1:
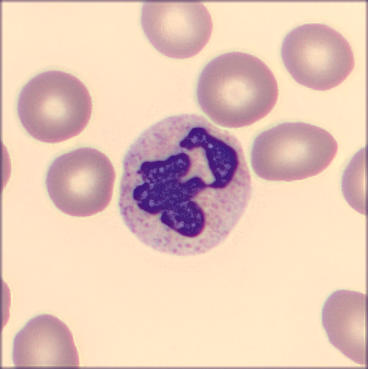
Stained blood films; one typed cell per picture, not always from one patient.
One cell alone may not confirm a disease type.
Neutrophil.
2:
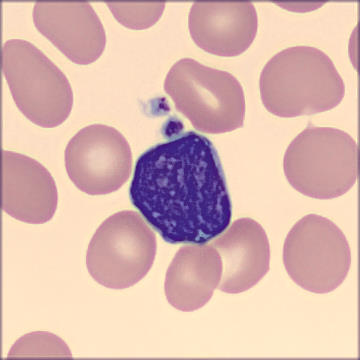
Chronic lymphocytic leukemia cell.